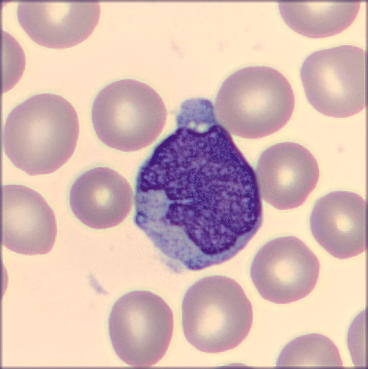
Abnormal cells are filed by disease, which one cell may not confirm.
Microscope photo of a blood film.
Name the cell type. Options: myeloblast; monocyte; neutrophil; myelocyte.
Monocyte.